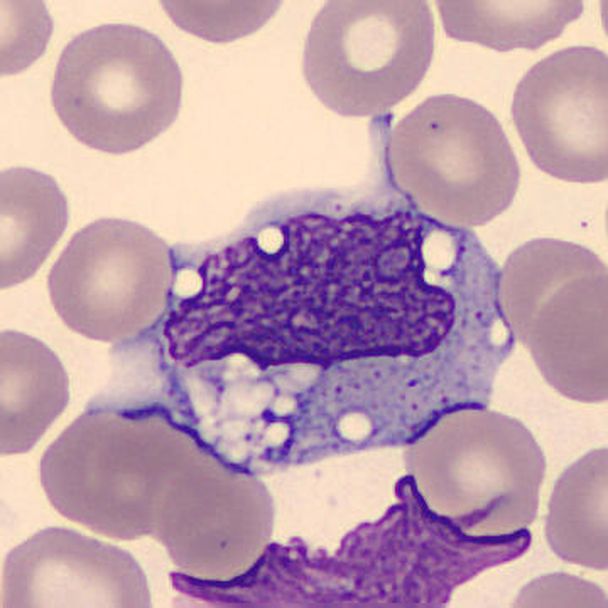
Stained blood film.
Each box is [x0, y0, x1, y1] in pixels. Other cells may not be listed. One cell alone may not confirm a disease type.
Monocyte: [133, 177, 522, 468]